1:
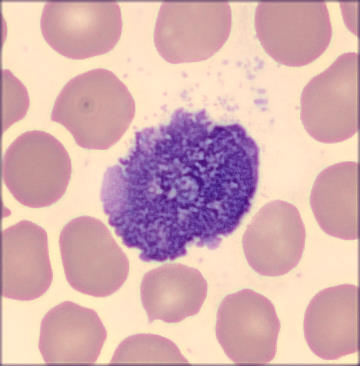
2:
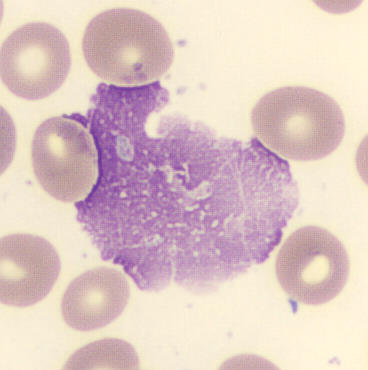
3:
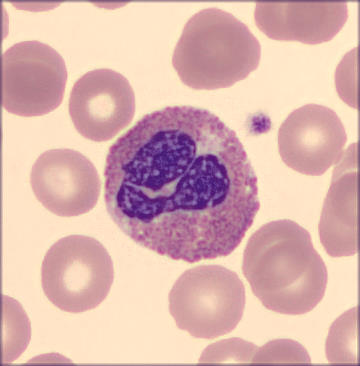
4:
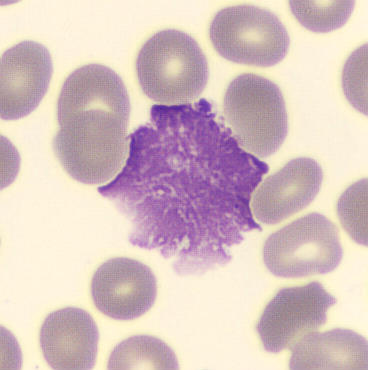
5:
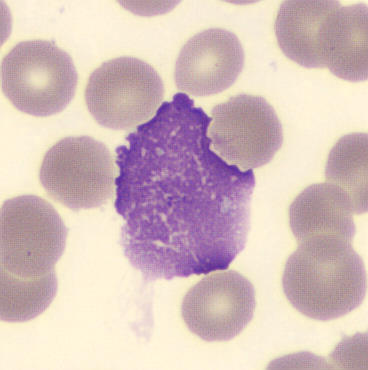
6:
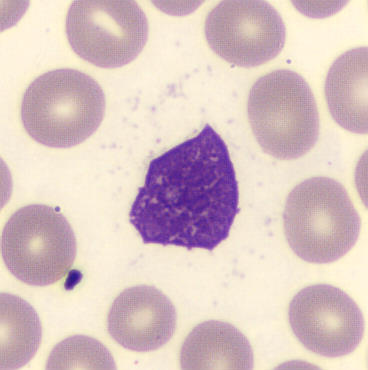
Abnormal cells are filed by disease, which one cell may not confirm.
Separate pictures from peripheral blood smears.
1: lysed cell
2: lysed cell
3: eosinophil
4: lysed cell
5: lysed cell
6: lysed cell